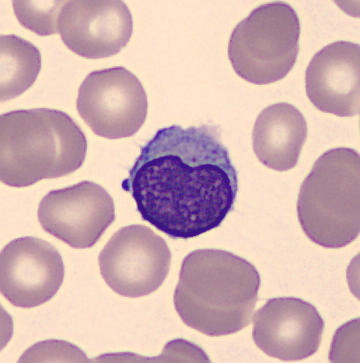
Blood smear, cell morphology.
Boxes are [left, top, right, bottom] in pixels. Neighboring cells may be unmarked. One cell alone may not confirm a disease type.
Large granular lymphocyte: [126, 121, 239, 240]